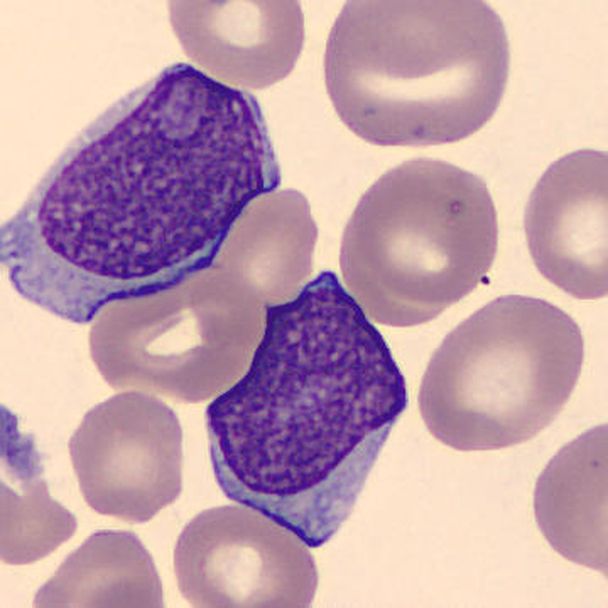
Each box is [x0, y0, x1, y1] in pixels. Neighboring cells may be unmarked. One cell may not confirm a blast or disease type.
Microscope photo of a blood film.
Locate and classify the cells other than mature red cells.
Myeloblast: [8, 61, 281, 323]
Undifferentiated blast: [204, 270, 410, 548]